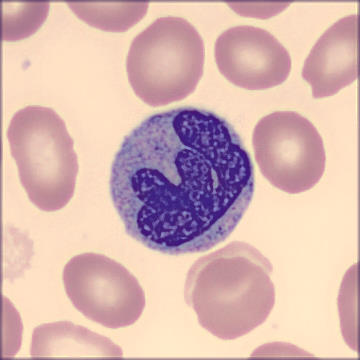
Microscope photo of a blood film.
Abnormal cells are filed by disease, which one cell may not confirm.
This is a monocyte.